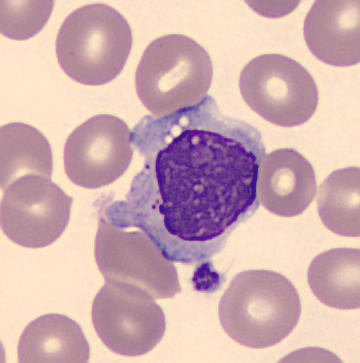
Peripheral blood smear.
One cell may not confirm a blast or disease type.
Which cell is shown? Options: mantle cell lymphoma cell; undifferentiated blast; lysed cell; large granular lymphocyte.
This is a large granular lymphocyte.